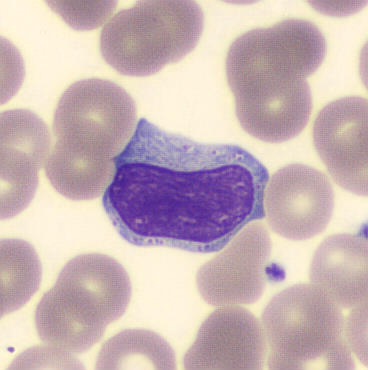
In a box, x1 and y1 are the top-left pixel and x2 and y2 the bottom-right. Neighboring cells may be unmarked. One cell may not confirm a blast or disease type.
Peripheral blood smear.
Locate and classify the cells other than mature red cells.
Hyperbasophilic/activated lymphocyte: x1=100 y1=120 x2=269 y2=256